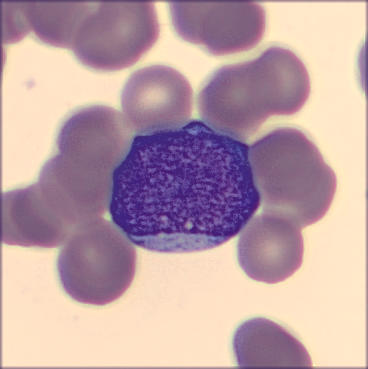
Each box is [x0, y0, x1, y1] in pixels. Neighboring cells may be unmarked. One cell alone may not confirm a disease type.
Microscope photo of a blood film.
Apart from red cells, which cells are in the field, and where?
Lymphoblast: [105, 119, 261, 256]